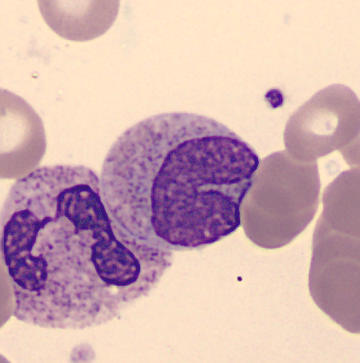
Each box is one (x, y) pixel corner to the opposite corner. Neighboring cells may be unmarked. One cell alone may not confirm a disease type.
Microscope photo of a blood film.
(99, 107) to (258, 252): metamyelocyte